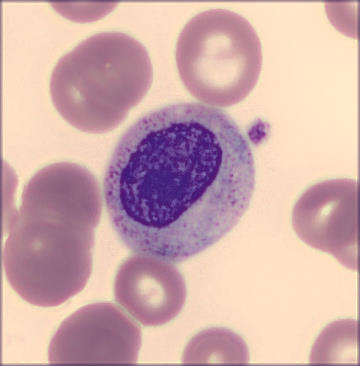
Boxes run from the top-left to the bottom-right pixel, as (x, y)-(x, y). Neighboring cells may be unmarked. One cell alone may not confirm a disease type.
Microscope photo of a blood film.
Myelocyte: (102, 101)-(254, 261)